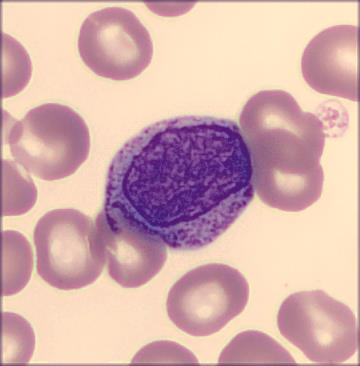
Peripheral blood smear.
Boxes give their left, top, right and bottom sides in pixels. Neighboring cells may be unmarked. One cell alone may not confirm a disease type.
left=101, top=111, right=255, bottom=253: myelocyte